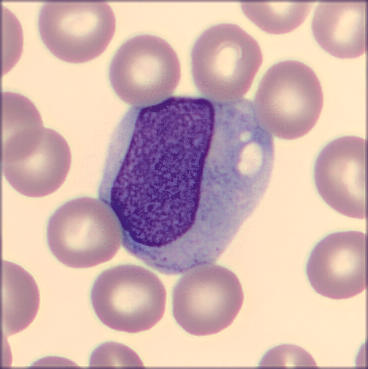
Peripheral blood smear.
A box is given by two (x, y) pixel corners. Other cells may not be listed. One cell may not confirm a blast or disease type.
Hyperbasophilic/activated lymphocyte: (98, 93)-(271, 277)